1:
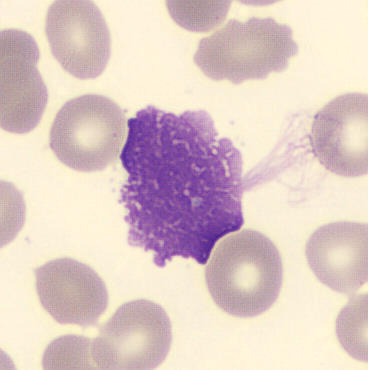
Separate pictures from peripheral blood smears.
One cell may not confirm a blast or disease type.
Lysed cell.
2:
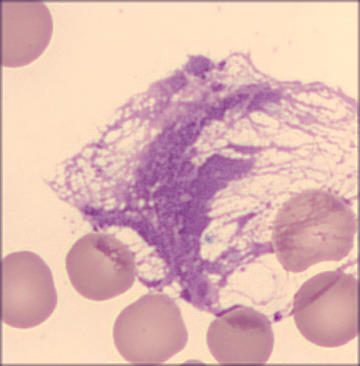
Lysed cell.
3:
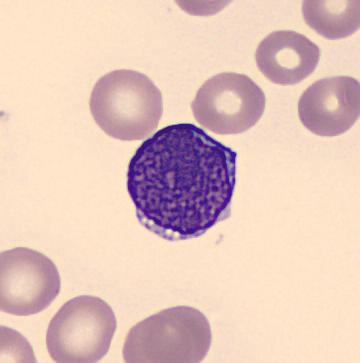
Lymphoblast.
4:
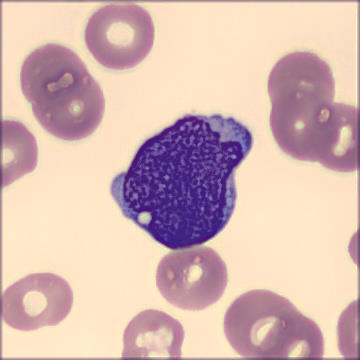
Undifferentiated blast.
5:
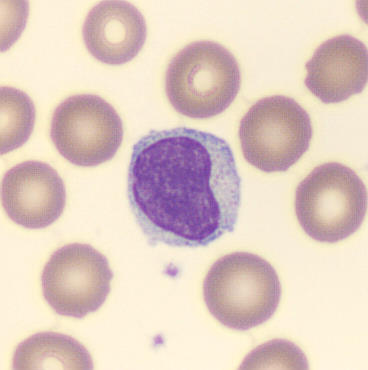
Large granular lymphocyte.
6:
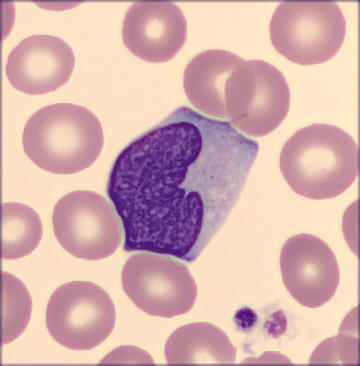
Hyperbasophilic/activated lymphocyte.